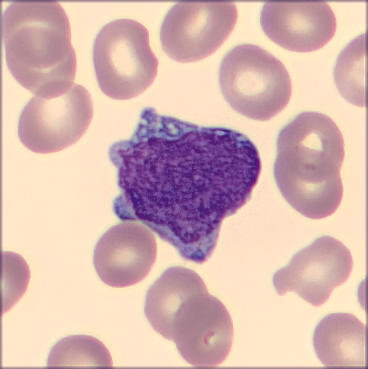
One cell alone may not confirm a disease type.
Peripheral blood smear.
This is an acute promyelocytic leukemia (AML-M3) cell.